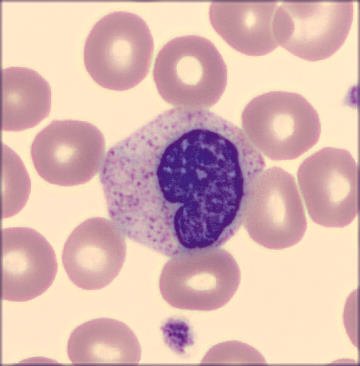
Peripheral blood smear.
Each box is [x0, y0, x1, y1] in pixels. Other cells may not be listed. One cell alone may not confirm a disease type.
Metamyelocyte: [98, 104, 257, 257]